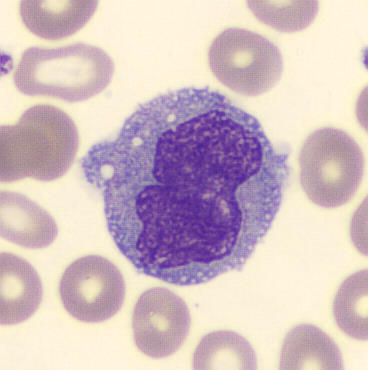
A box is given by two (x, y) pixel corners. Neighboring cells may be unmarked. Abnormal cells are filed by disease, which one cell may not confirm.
Blood smear, cell morphology.
(81, 82)-(290, 291): monocyte